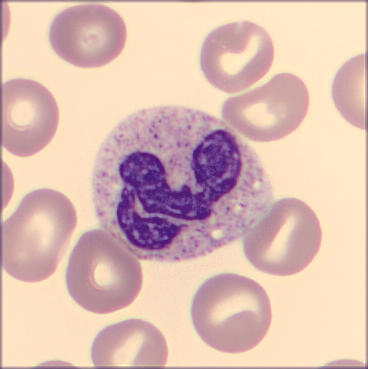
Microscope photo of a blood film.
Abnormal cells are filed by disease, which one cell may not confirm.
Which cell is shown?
The cell is a neutrophil.